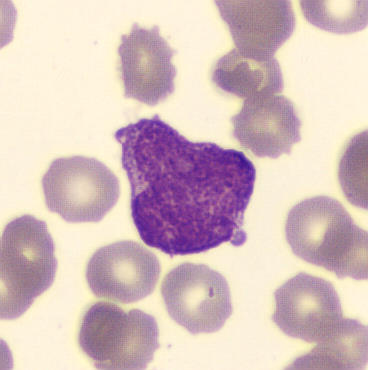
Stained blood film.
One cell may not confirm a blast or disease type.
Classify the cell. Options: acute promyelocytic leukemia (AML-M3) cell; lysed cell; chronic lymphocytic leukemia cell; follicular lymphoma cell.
Acute promyelocytic leukemia (AML-M3) cell.